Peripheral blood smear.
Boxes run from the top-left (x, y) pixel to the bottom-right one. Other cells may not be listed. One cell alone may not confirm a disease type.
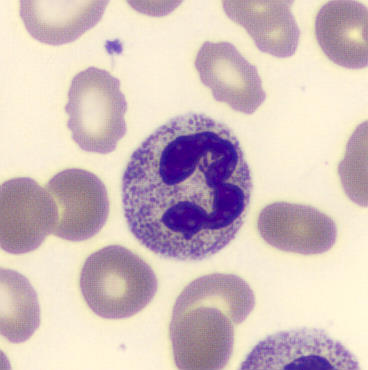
(118, 109) to (258, 264): neutrophil